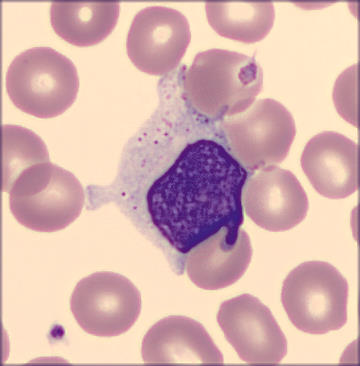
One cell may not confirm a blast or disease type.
Peripheral blood smear.
This is a large granular lymphocyte.